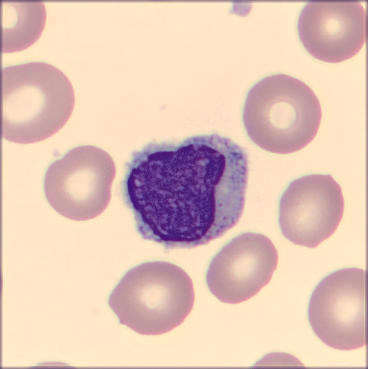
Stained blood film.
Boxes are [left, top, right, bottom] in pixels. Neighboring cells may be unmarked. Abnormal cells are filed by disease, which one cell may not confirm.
[122, 132, 249, 249]: lymphocyte